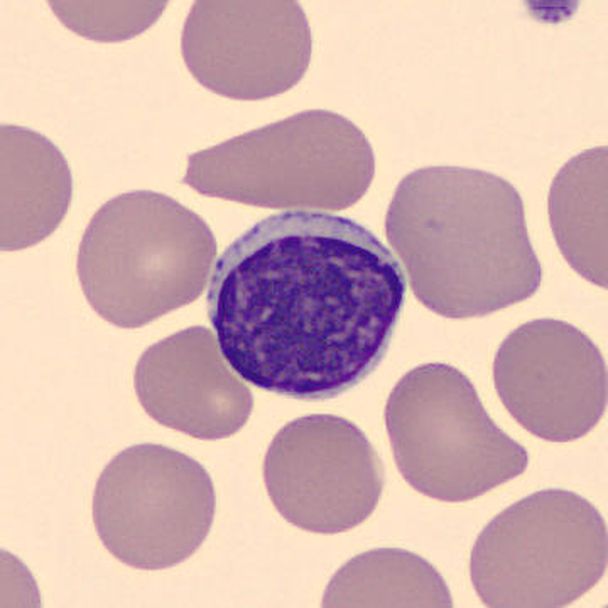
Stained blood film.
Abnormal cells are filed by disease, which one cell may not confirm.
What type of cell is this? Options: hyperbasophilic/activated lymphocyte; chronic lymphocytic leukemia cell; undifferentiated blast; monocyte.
Chronic lymphocytic leukemia cell.